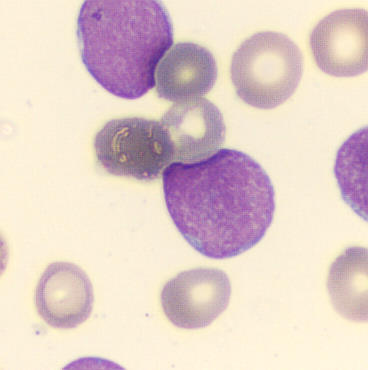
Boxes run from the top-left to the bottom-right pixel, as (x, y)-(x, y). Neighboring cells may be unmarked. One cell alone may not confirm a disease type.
Peripheral blood smear.
(78, 5)-(170, 87): lymphoblast
(161, 144)-(278, 260): lymphoblast